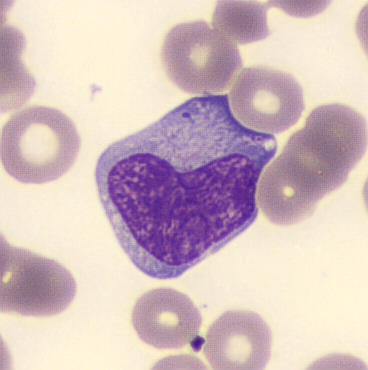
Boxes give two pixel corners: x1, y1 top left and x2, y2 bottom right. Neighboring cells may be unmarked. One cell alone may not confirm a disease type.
Blood smear, cell morphology.
Hyperbasophilic/activated lymphocyte: x1=92 y1=94 x2=278 y2=280